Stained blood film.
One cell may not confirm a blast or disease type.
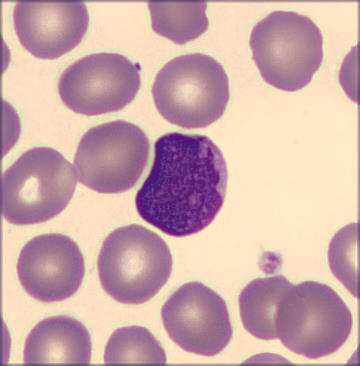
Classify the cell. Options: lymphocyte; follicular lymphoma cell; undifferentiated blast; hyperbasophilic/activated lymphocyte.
This is a follicular lymphoma cell.